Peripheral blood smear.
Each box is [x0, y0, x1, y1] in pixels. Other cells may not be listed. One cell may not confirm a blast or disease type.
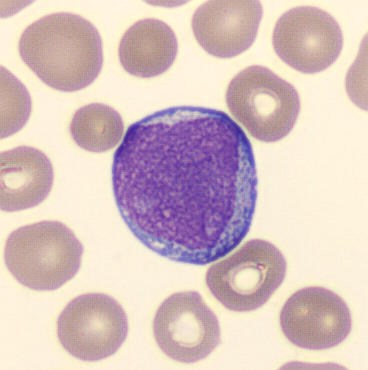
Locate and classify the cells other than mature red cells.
Monoblast: [109, 103, 260, 267]